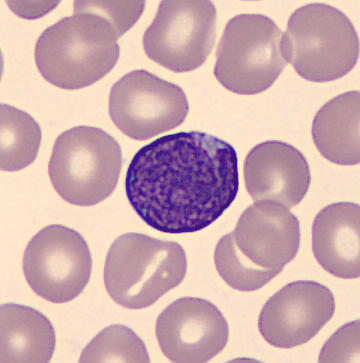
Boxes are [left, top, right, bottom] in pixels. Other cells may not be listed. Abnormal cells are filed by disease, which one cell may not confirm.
Peripheral blood smear.
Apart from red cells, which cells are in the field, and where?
Lymphoblast: [124, 128, 239, 236]